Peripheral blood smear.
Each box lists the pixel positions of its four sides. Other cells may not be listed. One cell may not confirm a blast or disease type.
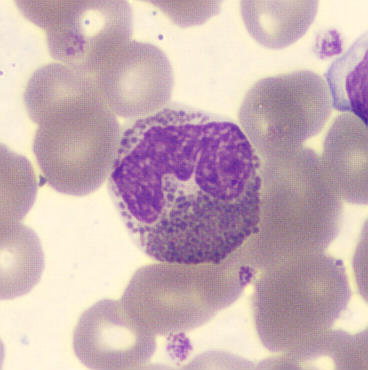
left=107, top=100, right=261, bottom=290: eosinophil
left=328, top=23, right=368, bottom=144: eosinophil